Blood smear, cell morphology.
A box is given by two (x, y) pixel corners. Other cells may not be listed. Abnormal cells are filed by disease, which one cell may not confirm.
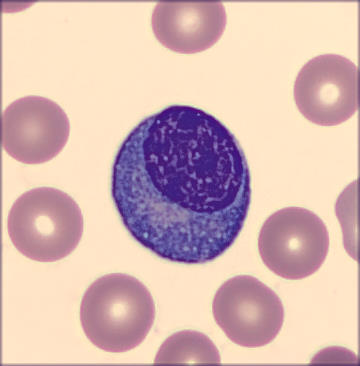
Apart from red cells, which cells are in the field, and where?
Hyperbasophilic/activated lymphocyte: (109, 104)-(253, 265)